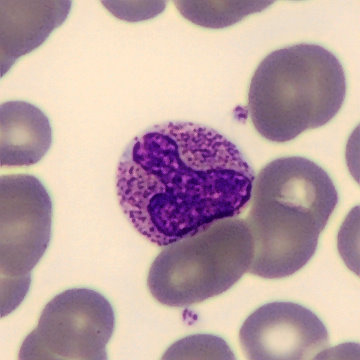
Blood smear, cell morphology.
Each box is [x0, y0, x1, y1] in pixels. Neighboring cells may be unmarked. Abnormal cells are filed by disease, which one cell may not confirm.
Neutrophil: [113, 117, 255, 248]